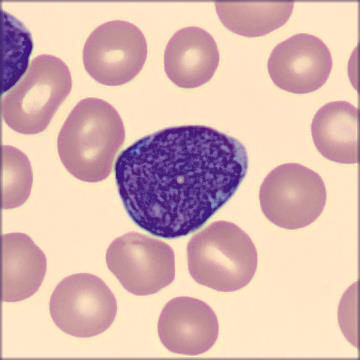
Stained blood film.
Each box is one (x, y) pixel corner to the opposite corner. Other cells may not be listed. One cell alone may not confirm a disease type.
Undifferentiated blast: (114, 121) to (250, 240)